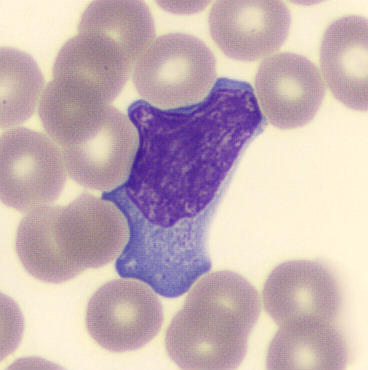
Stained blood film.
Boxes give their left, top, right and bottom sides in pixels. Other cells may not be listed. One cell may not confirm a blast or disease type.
Hyperbasophilic/activated lymphocyte: left=105, top=76, right=267, bottom=301